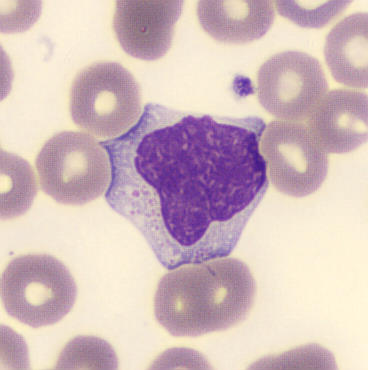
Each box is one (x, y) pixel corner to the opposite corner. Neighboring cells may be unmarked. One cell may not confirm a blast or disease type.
Stained blood film.
(99, 102) to (272, 272): hyperbasophilic/activated lymphocyte